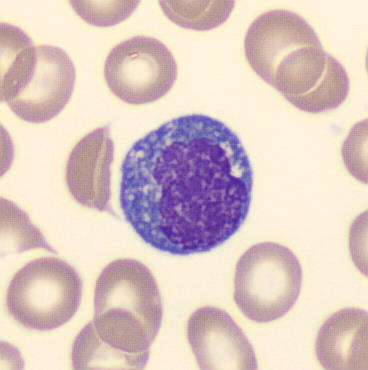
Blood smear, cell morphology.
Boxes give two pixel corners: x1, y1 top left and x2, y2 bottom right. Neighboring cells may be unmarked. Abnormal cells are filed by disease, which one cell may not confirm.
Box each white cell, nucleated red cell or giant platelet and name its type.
Hyperbasophilic/activated lymphocyte: x1=114 y1=106 x2=258 y2=259